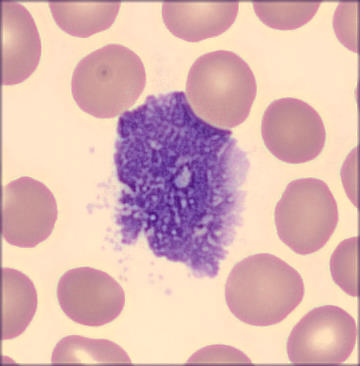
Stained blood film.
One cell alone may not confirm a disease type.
Cell type: lysed cell.